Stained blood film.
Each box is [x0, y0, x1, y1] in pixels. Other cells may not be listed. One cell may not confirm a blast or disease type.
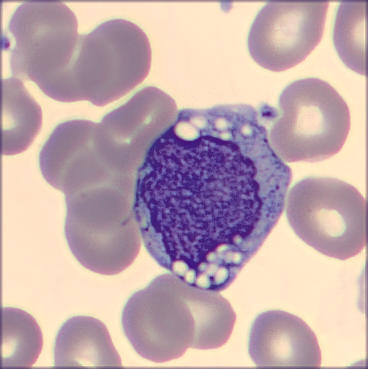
[131, 101, 291, 291]: monocyte